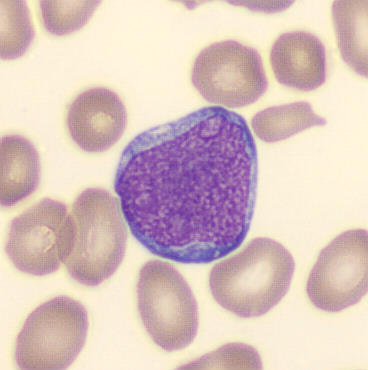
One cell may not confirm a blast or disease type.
Stained blood film.
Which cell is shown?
Myeloblast.